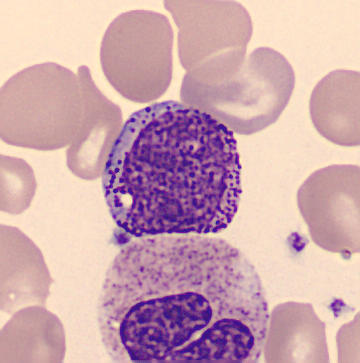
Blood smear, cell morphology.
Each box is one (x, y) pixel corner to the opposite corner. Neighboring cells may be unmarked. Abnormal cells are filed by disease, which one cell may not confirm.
Myelocyte: (99, 98) to (242, 249)